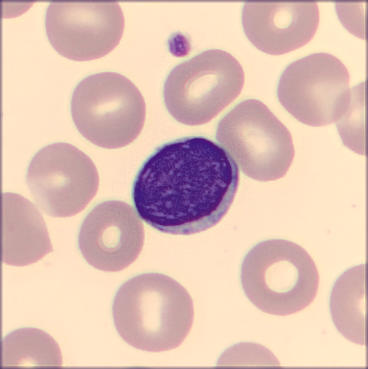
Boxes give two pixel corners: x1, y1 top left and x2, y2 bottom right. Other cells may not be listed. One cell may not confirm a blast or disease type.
Stained blood film.
Chronic lymphocytic leukemia cell: x1=130 y1=134 x2=240 y2=236